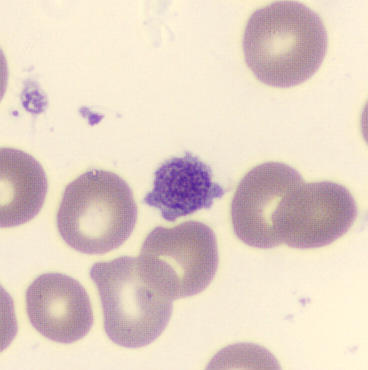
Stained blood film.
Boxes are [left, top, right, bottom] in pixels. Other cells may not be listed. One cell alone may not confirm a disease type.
Giant platelet: [143, 154, 224, 221]